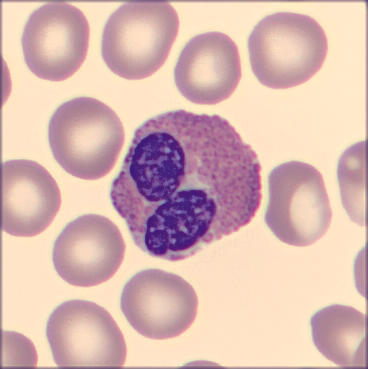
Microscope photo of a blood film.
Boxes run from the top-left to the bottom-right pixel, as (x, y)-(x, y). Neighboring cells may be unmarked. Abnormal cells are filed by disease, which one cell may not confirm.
Eosinophil: (109, 108)-(263, 262)